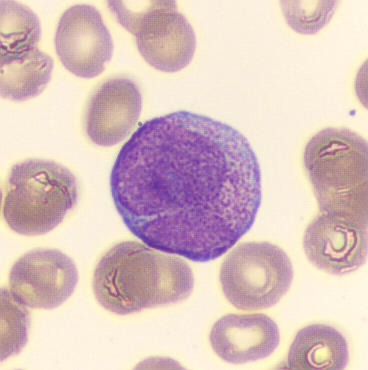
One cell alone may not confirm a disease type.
Stained blood film.
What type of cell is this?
Acute promyelocytic leukemia (AML-M3) cell.